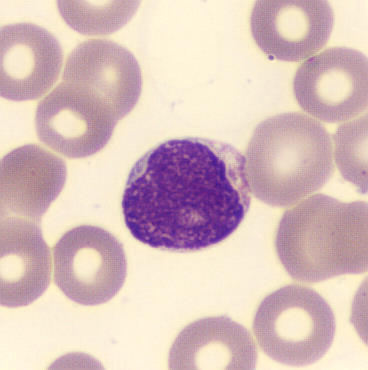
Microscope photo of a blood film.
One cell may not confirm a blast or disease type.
Classified as an undifferentiated blast.